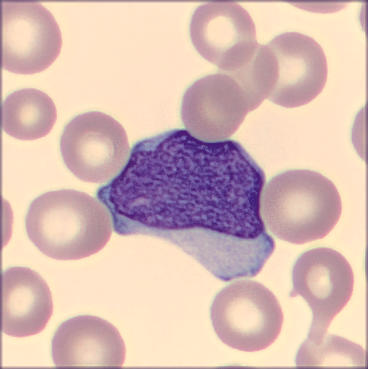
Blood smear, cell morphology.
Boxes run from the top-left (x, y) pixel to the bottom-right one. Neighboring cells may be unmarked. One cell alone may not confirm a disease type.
Myeloblast: (97, 124) to (272, 283)